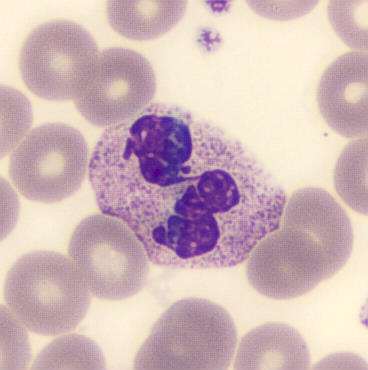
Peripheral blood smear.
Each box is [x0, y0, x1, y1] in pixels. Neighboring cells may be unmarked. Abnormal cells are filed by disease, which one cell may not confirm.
[85, 99, 287, 274]: neutrophil